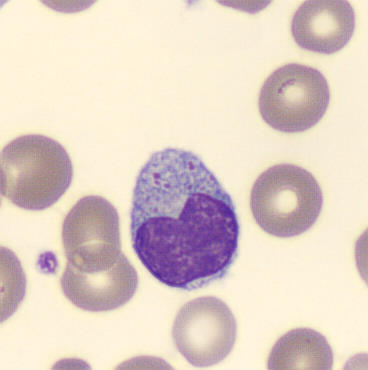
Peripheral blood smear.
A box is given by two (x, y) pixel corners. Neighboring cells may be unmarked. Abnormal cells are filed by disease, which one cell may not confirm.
Large granular lymphocyte: (127, 142)-(242, 292)